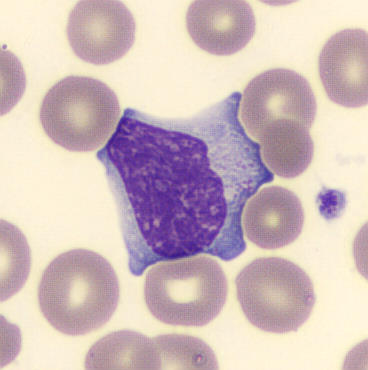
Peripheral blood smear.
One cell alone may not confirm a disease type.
Hyperbasophilic/activated lymphocyte.